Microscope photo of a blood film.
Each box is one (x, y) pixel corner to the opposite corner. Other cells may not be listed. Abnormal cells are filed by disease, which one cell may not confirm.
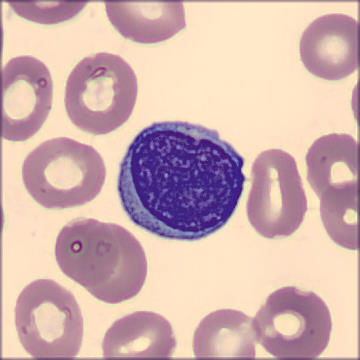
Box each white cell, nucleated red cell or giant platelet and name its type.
Mantle cell lymphoma cell: (116, 118) to (248, 243)